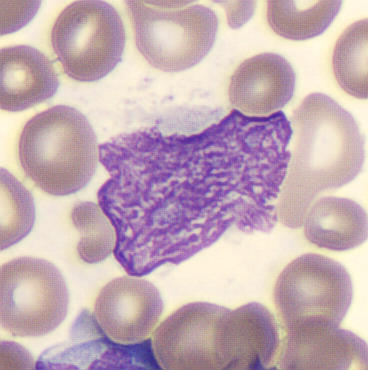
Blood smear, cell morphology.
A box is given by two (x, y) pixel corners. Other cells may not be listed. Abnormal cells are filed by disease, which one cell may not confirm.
Lysed cell: (93, 98)-(292, 278)